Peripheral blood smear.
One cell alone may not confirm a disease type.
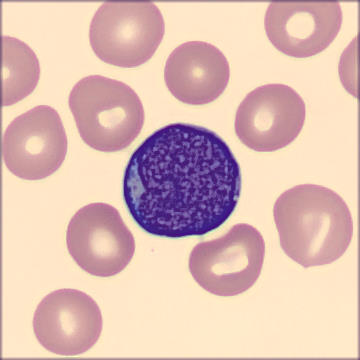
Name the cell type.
This is an undifferentiated blast.